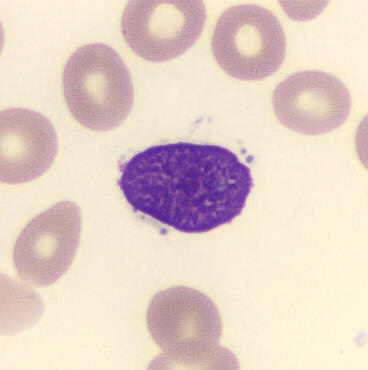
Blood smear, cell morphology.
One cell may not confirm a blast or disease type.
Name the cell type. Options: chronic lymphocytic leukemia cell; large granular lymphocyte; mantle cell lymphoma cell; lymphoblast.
Mantle cell lymphoma cell.